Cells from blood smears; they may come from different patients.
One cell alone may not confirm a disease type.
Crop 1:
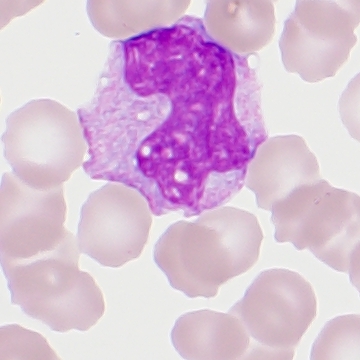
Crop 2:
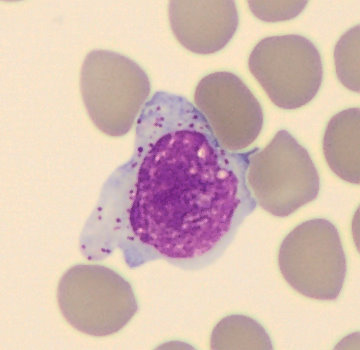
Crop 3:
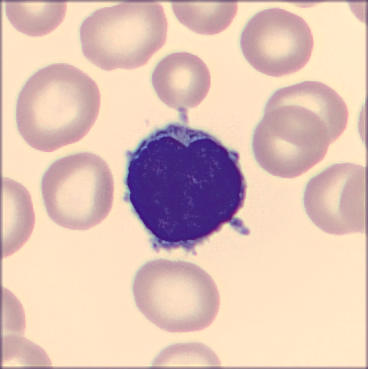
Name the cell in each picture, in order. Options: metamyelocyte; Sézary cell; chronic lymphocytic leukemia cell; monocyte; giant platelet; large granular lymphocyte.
Crop 1: monocyte
Crop 2: chronic lymphocytic leukemia cell
Crop 3: Sézary cell